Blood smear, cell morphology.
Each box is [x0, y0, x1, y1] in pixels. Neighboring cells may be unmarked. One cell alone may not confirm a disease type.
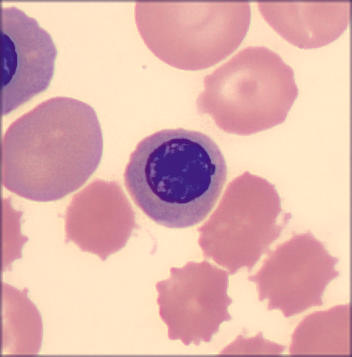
Erythroblast: [0, 5, 56, 116]
Erythroblast: [125, 126, 227, 228]